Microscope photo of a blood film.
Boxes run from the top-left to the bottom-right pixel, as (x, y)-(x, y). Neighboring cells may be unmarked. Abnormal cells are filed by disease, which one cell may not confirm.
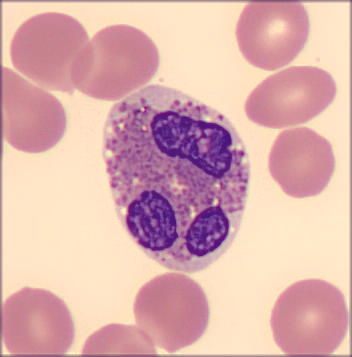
(102, 83)-(251, 276): eosinophil